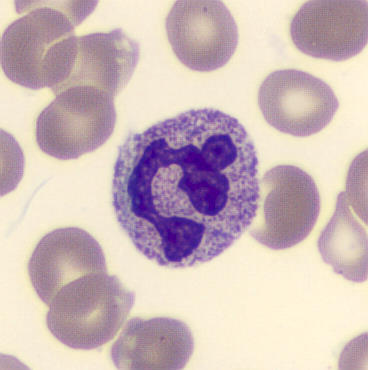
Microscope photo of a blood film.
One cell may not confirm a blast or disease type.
This is a neutrophil.